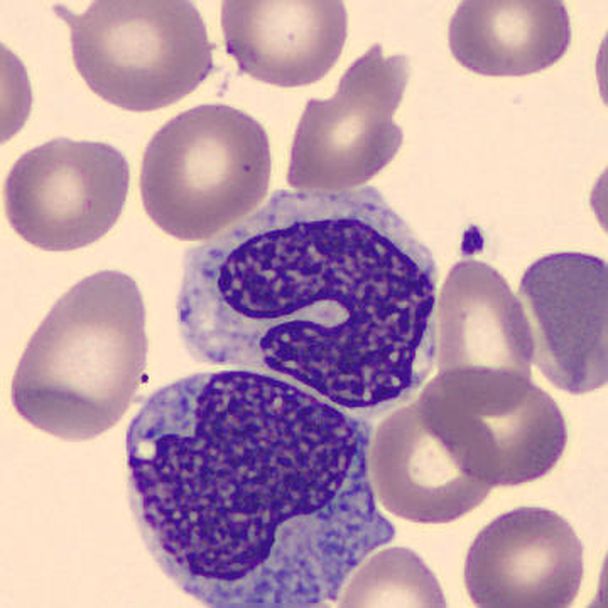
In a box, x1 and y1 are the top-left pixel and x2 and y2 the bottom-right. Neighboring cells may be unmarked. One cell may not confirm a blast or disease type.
Blood smear, cell morphology.
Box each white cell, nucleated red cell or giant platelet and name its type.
Metamyelocyte: x1=123 y1=366 x2=394 y2=607
Metamyelocyte: x1=180 y1=184 x2=437 y2=422